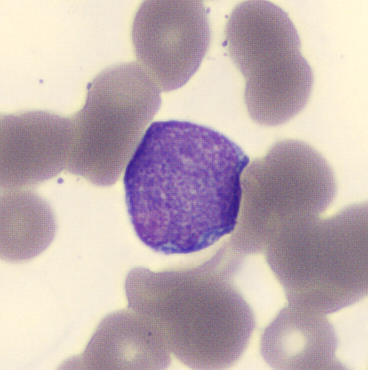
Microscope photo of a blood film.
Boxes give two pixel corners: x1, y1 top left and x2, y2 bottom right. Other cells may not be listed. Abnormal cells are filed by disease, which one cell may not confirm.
Undifferentiated blast: x1=121 y1=118 x2=249 y2=258